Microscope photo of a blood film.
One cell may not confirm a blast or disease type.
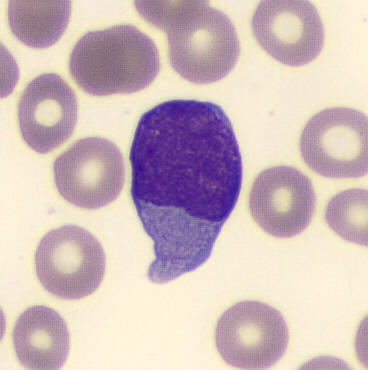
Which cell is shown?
Myeloblast.